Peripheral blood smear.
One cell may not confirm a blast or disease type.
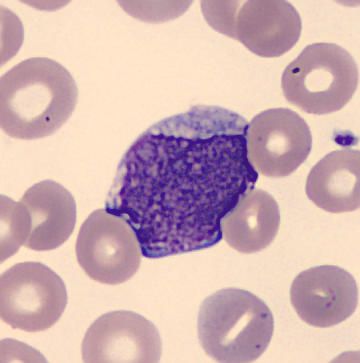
This is a myeloblast.